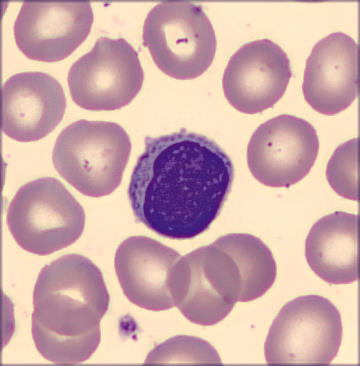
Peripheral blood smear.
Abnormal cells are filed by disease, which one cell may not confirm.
The cell is a large granular lymphocyte.